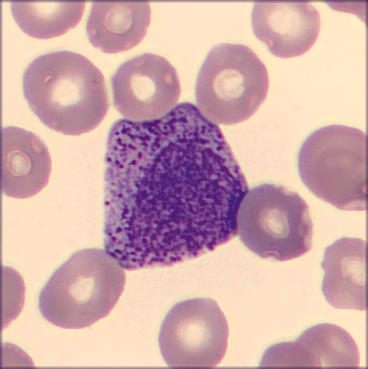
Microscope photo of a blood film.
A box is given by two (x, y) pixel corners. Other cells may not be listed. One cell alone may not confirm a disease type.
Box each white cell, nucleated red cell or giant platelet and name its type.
Myelocyte: (98, 101)-(250, 270)